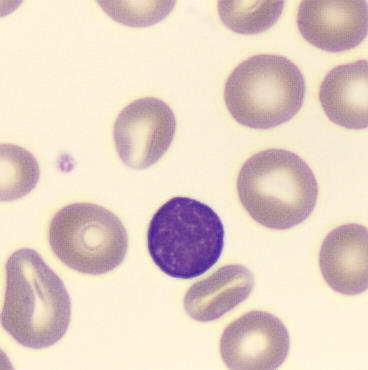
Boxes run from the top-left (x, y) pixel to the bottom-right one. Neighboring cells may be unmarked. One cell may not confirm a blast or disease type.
Microscope photo of a blood film.
(143, 192) to (227, 280): follicular lymphoma cell